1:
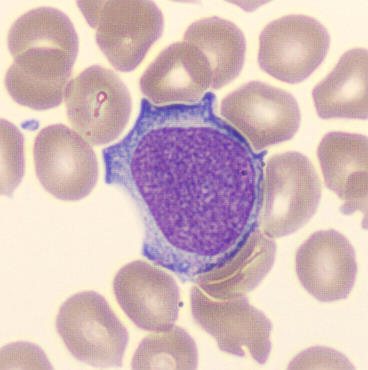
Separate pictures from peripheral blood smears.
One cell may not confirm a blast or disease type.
Monoblast.
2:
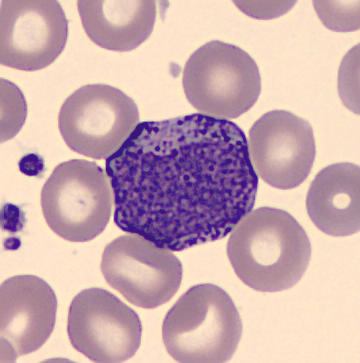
Promyelocyte.